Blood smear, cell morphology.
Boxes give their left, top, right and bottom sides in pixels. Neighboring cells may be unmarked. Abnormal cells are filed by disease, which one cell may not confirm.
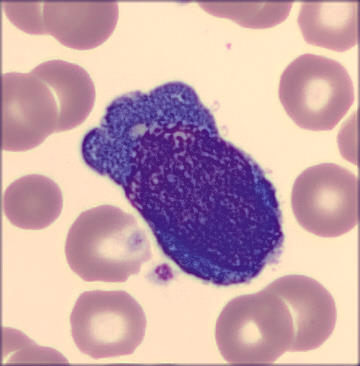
Hyperbasophilic/activated lymphocyte: left=81, top=81, right=282, bottom=287